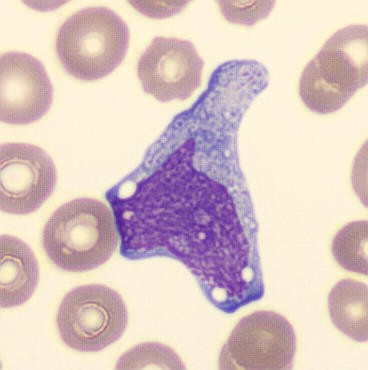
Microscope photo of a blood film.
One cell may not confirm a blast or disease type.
Classified as a myeloblast.